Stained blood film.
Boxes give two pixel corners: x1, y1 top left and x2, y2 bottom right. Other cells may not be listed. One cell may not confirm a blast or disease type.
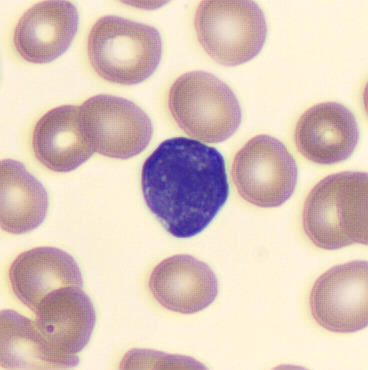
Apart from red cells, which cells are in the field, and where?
Lymphoblast: x1=138 y1=133 x2=232 y2=240